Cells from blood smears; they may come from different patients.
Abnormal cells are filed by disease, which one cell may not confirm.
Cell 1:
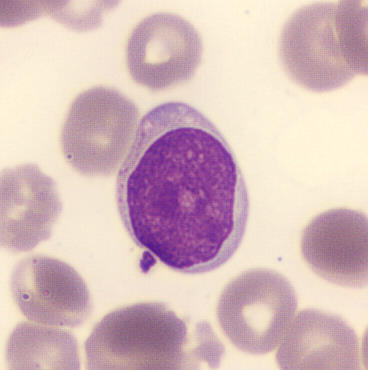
Myeloblast.
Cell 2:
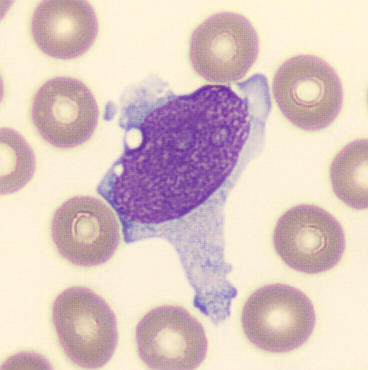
Myeloblast.
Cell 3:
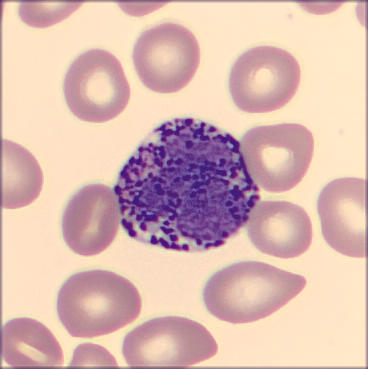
Basophil.
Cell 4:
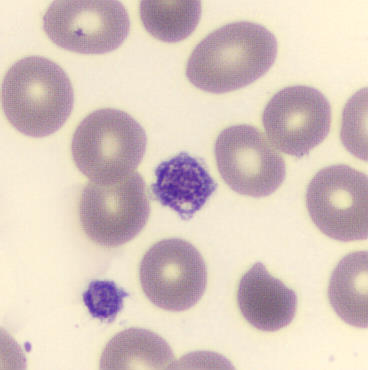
Giant platelet.